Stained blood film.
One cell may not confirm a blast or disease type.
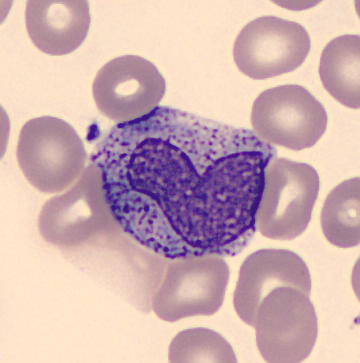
Cell type: metamyelocyte.